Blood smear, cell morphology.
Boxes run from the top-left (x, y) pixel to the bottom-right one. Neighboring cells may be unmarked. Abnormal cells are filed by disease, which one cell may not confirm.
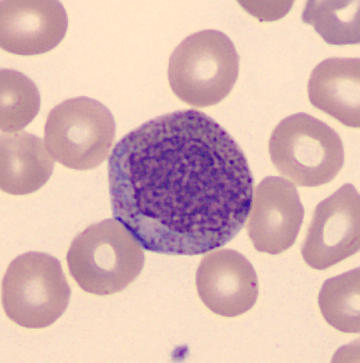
Myelocyte: (106, 109) to (255, 256)